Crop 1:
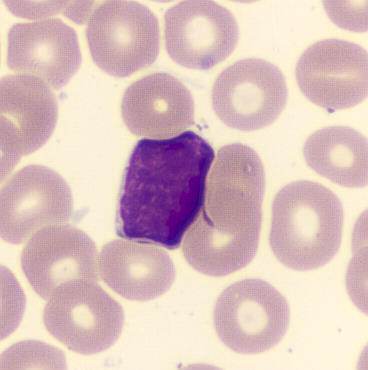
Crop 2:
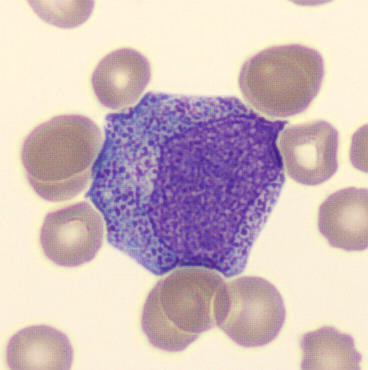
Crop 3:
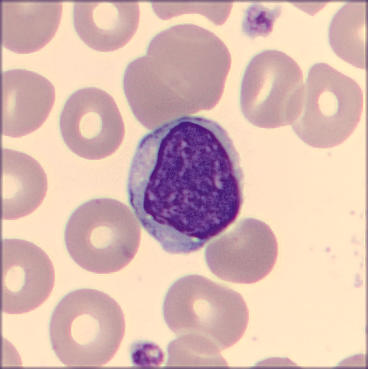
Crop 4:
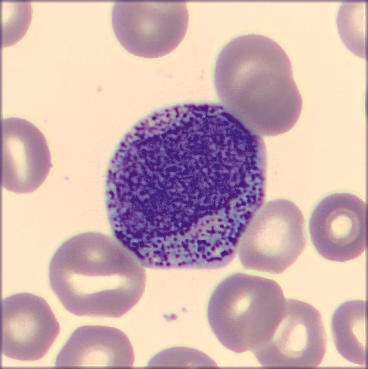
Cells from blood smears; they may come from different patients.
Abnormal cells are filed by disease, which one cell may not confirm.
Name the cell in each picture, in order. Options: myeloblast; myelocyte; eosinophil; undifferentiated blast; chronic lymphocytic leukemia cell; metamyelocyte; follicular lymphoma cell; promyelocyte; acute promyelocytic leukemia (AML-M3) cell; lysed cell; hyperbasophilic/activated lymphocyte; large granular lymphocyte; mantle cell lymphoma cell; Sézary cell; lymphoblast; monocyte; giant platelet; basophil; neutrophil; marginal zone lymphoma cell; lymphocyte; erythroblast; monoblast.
Crop 1: follicular lymphoma cell
Crop 2: promyelocyte
Crop 3: chronic lymphocytic leukemia cell
Crop 4: myelocyte